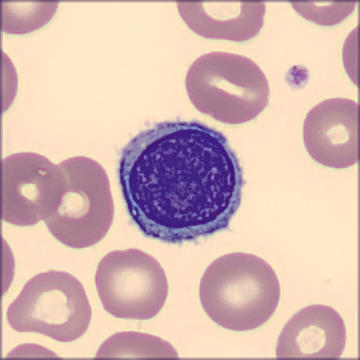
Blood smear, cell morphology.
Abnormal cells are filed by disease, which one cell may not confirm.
Classified as a mantle cell lymphoma cell.